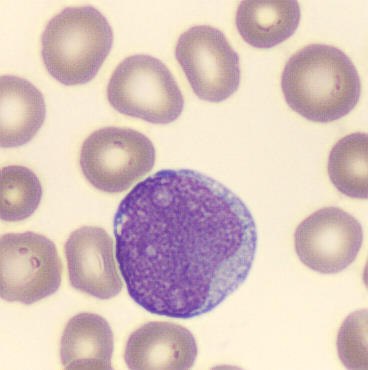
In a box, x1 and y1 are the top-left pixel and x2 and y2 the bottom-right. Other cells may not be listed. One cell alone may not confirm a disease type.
Microscope photo of a blood film.
Undifferentiated blast: x1=109 y1=162 x2=261 y2=323